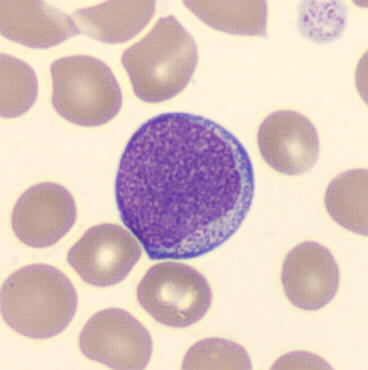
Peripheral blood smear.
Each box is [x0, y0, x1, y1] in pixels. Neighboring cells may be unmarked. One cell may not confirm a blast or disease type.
Monoblast: [112, 107, 257, 260]